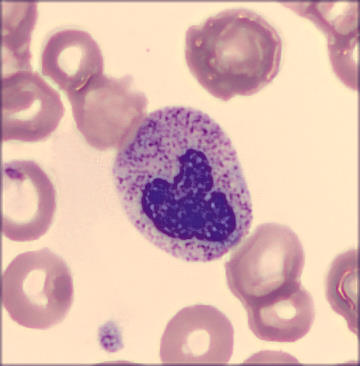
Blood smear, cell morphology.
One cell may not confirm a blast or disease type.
Neutrophil.